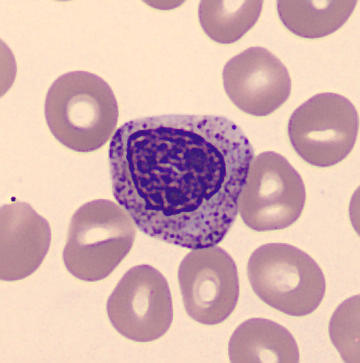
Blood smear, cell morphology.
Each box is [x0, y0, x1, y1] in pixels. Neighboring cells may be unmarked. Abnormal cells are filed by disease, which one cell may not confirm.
Metamyelocyte: [107, 110, 251, 250]